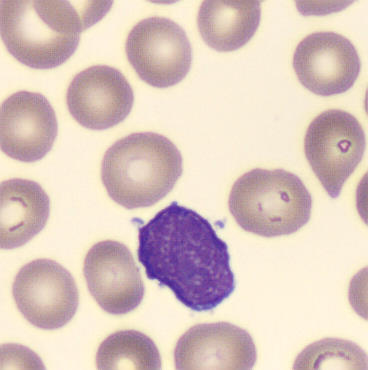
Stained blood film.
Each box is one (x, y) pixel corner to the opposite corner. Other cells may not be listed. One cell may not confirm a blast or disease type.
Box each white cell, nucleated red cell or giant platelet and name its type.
Lymphoblast: (135, 198) to (237, 314)